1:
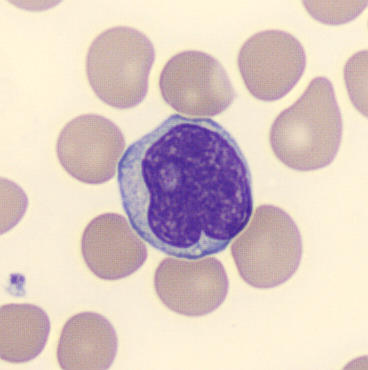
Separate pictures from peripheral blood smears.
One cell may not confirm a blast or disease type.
Hyperbasophilic/activated lymphocyte.
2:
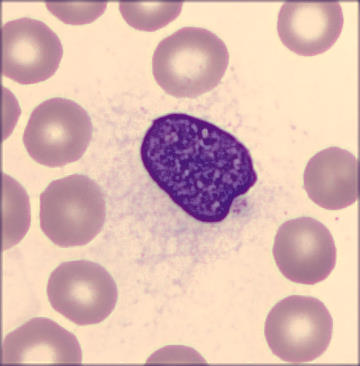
Lysed cell.
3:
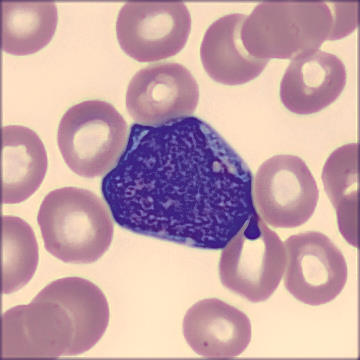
Myeloblast.